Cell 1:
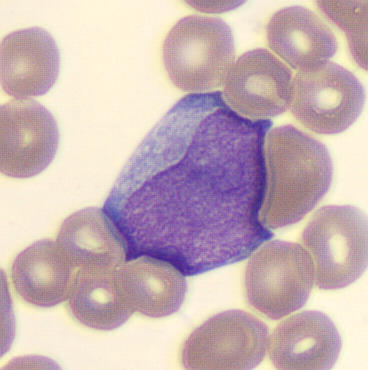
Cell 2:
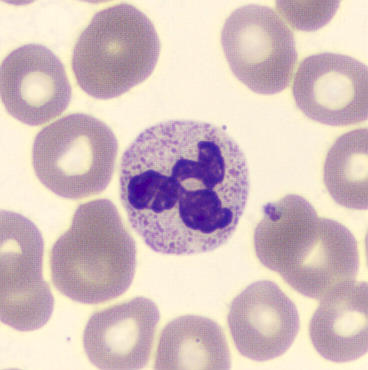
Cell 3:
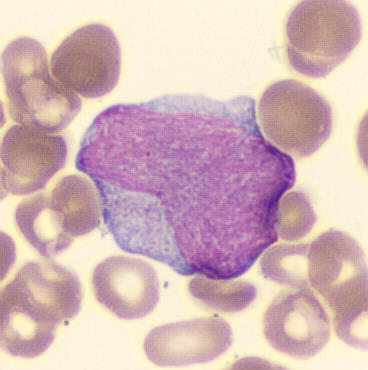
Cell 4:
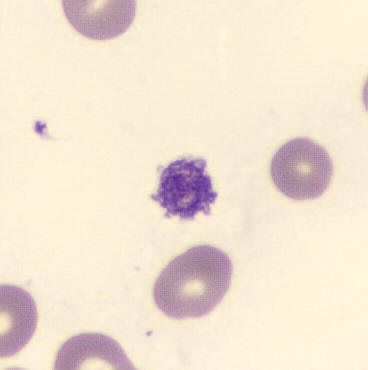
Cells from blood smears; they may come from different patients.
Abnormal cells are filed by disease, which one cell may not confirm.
Cell 1: myeloblast
Cell 2: neutrophil
Cell 3: acute promyelocytic leukemia (AML-M3) cell
Cell 4: giant platelet